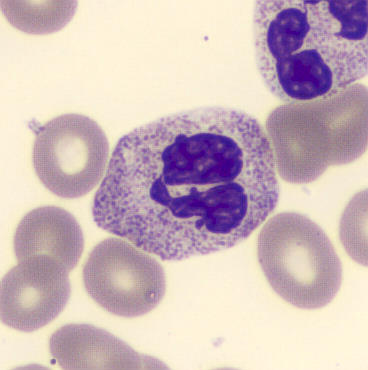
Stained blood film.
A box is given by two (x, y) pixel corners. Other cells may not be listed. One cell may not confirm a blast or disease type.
(91, 101)-(281, 262): neutrophil